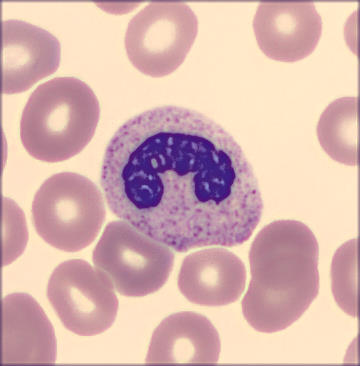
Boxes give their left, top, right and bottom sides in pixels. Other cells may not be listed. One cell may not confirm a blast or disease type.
Stained blood film.
Neutrophil: left=99, top=102, right=261, bottom=253